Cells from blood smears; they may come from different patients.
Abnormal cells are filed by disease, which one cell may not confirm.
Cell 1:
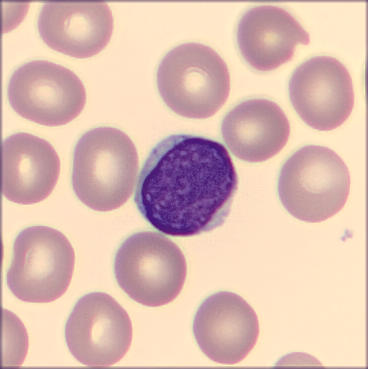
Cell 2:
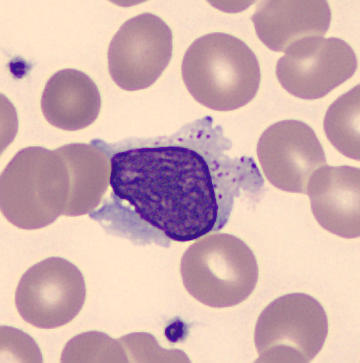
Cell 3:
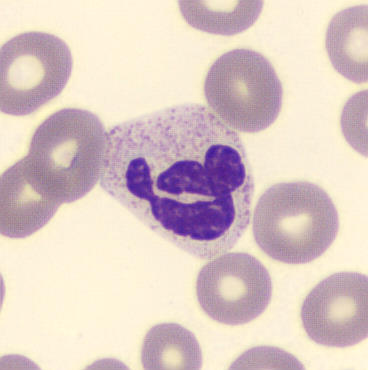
Cell 1: lymphocyte
Cell 2: large granular lymphocyte
Cell 3: neutrophil